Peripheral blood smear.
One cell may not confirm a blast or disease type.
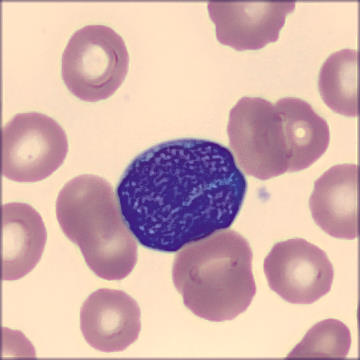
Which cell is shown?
Undifferentiated blast.